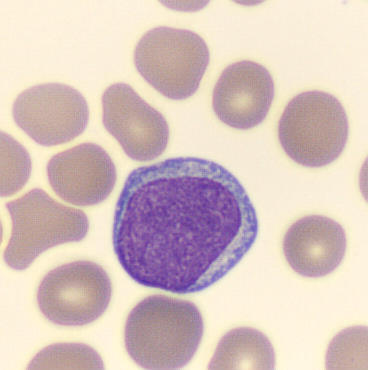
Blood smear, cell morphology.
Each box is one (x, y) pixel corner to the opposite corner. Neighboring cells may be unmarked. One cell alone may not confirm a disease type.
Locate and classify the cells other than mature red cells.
Undifferentiated blast: (109, 154) to (261, 298)